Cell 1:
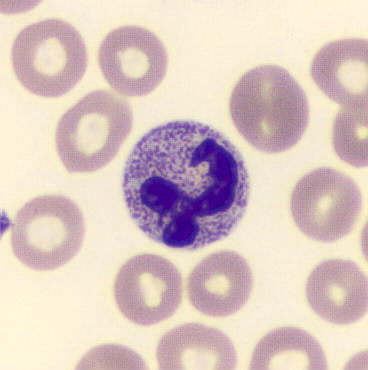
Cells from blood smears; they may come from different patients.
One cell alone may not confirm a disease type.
Neutrophil.
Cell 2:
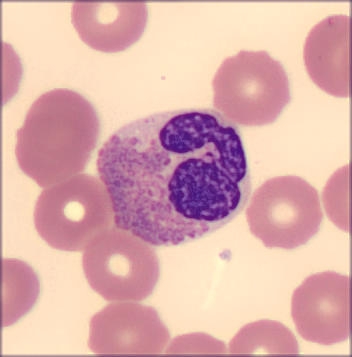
Eosinophil.
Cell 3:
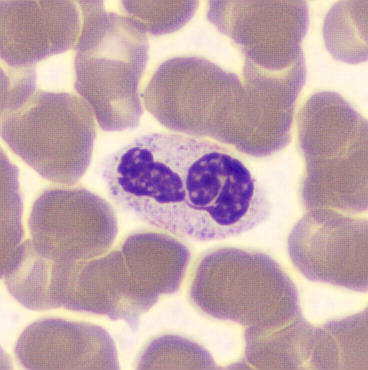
Neutrophil.
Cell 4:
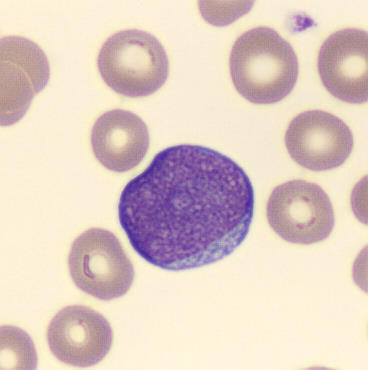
Undifferentiated blast.